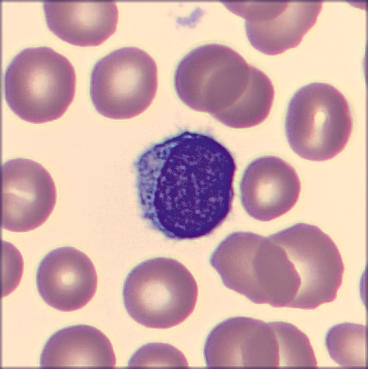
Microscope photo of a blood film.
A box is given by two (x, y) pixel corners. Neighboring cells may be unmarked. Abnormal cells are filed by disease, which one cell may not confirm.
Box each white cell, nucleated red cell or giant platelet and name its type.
Lymphocyte: (133, 127)-(236, 241)